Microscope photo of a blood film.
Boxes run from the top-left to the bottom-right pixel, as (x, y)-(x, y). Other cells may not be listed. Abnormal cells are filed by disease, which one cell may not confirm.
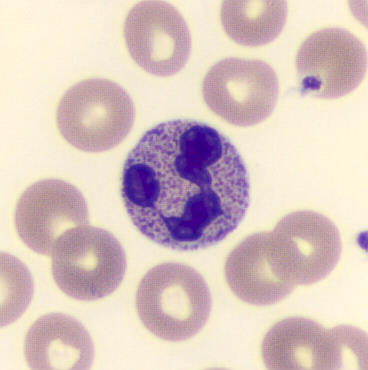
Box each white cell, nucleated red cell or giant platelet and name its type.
Neutrophil: (118, 114)-(254, 253)